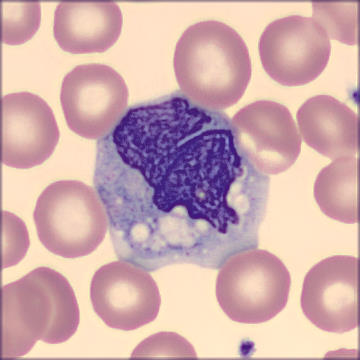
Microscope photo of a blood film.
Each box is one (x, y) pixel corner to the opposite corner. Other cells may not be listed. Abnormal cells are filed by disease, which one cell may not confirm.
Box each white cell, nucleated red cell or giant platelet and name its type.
Monocyte: (90, 91) to (269, 273)